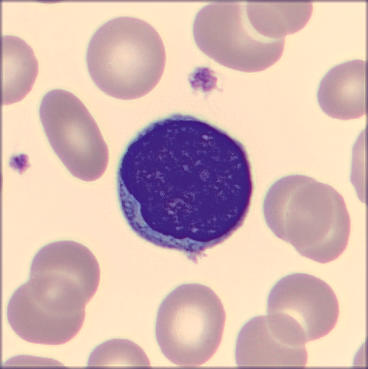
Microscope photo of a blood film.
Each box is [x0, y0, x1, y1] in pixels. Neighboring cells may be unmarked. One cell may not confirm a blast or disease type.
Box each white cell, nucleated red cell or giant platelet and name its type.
Sézary cell: [113, 112, 254, 260]